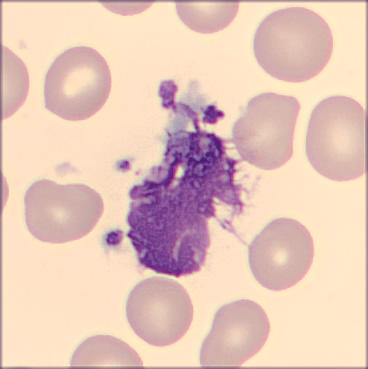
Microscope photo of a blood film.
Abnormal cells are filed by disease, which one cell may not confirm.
Lysed cell.